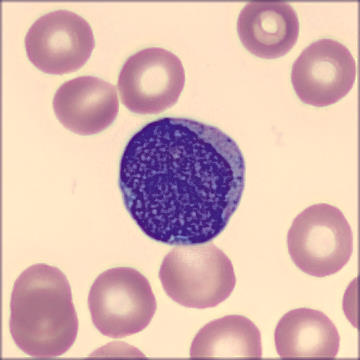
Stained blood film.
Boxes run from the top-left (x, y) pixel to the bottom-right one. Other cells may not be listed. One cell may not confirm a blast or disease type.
Acute promyelocytic leukemia (AML-M3) cell: (117, 114) to (249, 248)